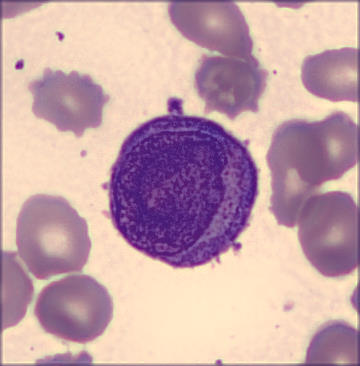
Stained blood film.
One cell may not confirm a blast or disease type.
Acute promyelocytic leukemia (AML-M3) cell.